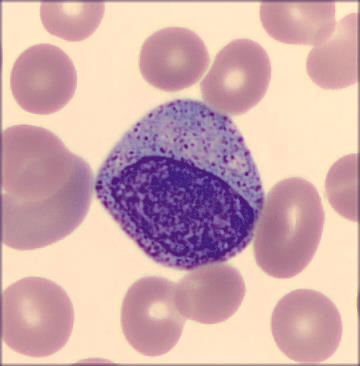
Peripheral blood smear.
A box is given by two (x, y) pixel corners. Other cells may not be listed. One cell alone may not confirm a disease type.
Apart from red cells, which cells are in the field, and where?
Myelocyte: (93, 98)-(265, 271)